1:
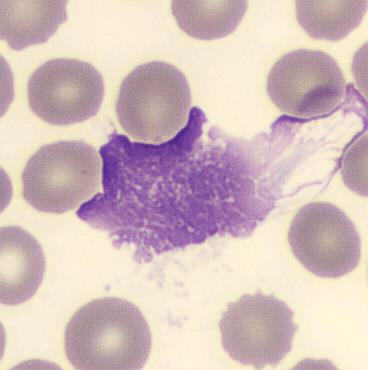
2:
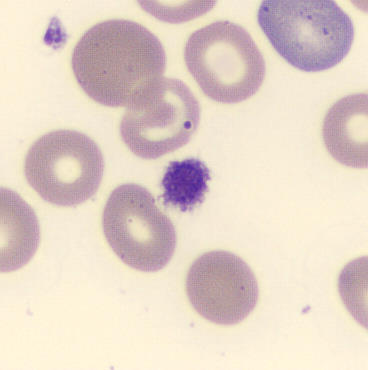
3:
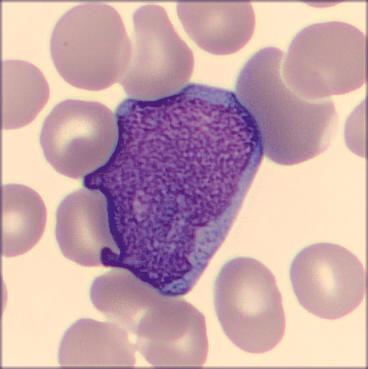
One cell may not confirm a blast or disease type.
Separate pictures from peripheral blood smears.
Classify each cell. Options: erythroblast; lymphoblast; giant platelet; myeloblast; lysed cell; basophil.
1: lysed cell
2: giant platelet
3: myeloblast